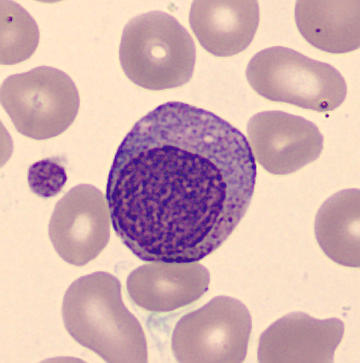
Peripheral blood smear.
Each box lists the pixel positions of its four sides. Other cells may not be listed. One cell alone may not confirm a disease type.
left=103, top=100, right=257, bottom=265: myelocyte